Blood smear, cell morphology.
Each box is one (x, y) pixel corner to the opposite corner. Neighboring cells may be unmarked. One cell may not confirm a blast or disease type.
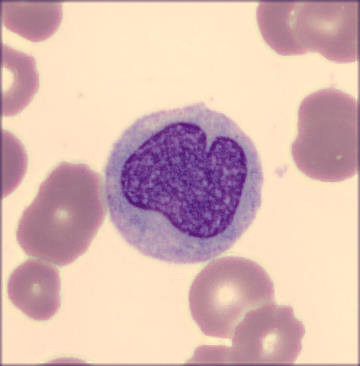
(101, 102) to (264, 267): monocyte